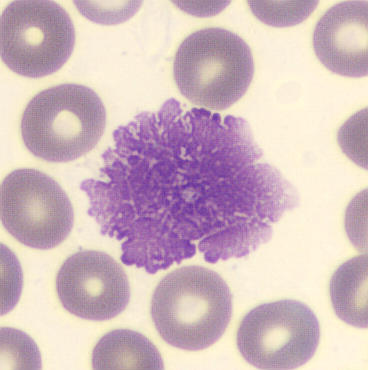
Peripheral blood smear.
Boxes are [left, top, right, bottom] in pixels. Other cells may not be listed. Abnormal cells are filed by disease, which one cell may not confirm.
Lysed cell: [81, 96, 294, 279]